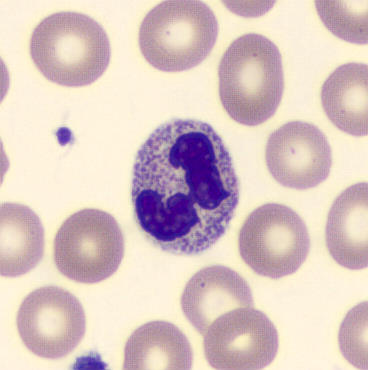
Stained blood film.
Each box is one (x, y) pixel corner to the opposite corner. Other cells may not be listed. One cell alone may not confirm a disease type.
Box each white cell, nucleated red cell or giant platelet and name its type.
Neutrophil: (128, 115) to (243, 259)